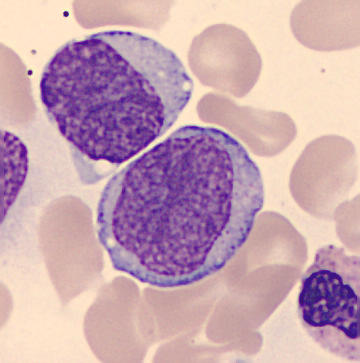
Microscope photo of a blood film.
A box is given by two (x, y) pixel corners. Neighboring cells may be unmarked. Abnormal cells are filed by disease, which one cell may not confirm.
(38, 30)-(193, 187): monoblast
(93, 124)-(264, 287): monoblast